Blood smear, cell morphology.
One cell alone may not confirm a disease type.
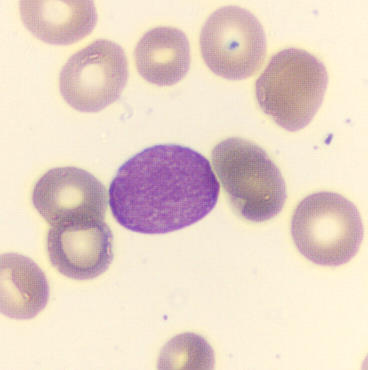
Lymphoblast.